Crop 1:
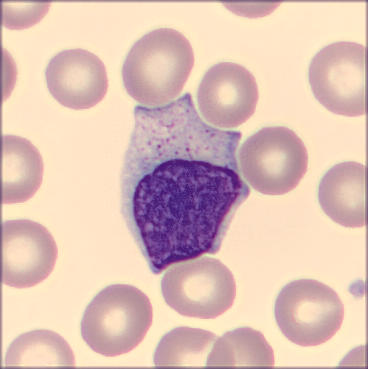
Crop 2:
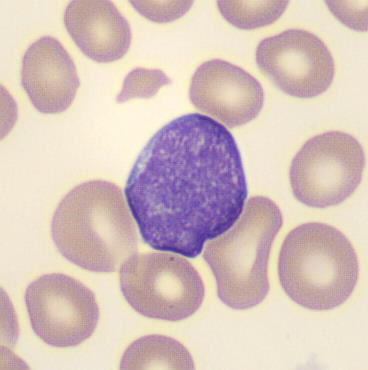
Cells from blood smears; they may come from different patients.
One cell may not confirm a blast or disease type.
Crop 1: large granular lymphocyte
Crop 2: undifferentiated blast